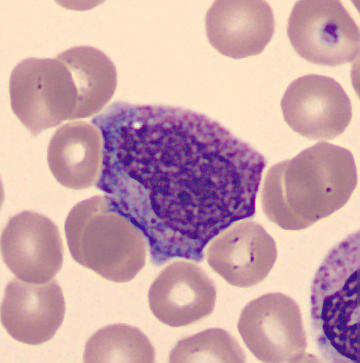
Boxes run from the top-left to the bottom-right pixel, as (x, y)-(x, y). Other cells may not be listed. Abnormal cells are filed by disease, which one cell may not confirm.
Peripheral blood smear.
Myelocyte: (92, 99)-(263, 265)